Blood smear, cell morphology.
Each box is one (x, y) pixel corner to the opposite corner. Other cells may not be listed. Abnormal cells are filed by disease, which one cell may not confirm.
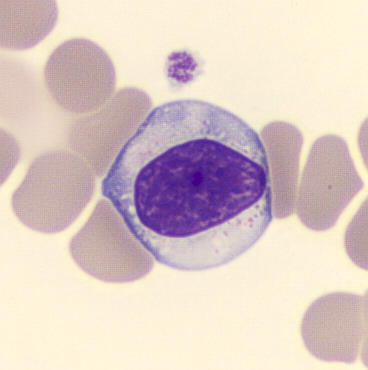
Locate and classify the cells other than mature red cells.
Large granular lymphocyte: (101, 98) to (276, 274)